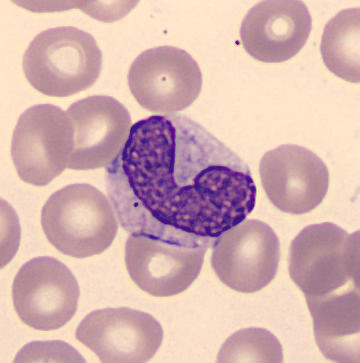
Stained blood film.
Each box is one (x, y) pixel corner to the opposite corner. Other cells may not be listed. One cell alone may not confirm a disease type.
Metamyelocyte: (103, 109) to (254, 250)